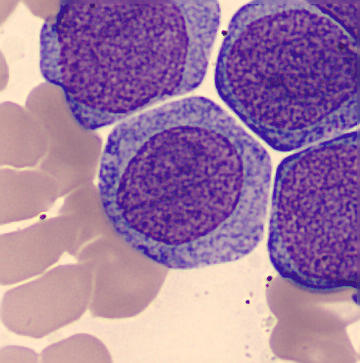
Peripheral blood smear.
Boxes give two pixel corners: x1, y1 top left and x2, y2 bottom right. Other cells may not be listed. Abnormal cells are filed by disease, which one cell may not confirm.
x1=46 y1=3 x2=190 y2=105: monoblast
x1=96 y1=95 x2=273 y2=272: monoblast
x1=215 y1=0 x2=310 y2=176: monoblast
3 cells are marked: monoblast (3).